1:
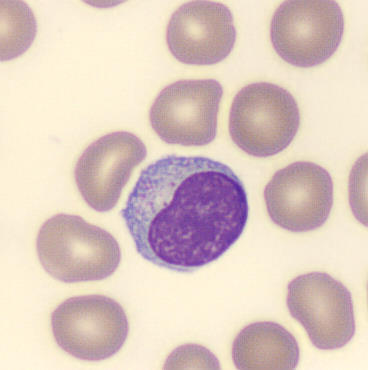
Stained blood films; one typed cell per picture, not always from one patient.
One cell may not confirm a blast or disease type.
Large granular lymphocyte.
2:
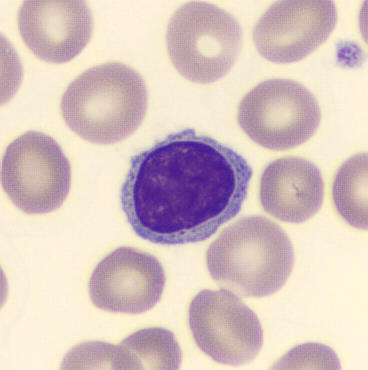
Marginal zone lymphoma cell.
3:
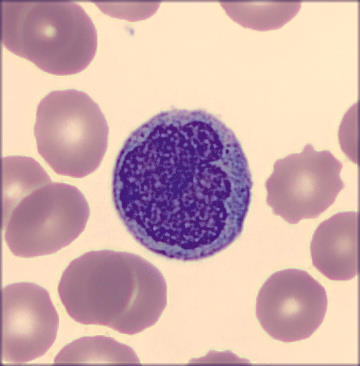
Monocyte.